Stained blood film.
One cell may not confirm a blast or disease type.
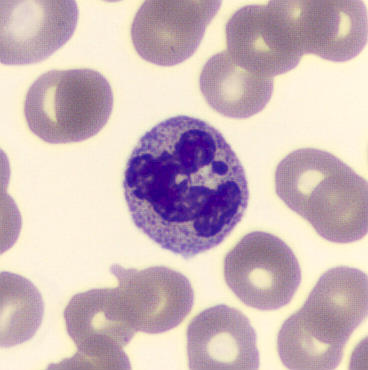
Classified as a neutrophil.